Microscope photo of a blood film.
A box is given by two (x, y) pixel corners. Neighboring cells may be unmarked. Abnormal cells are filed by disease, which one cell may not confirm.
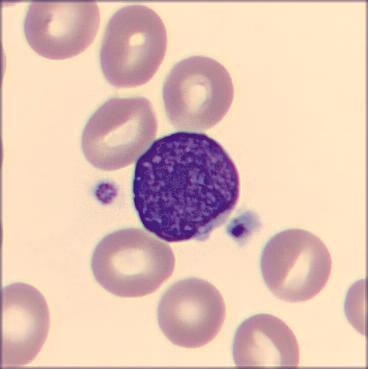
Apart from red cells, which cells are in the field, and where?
Lymphoblast: (129, 130)-(241, 243)